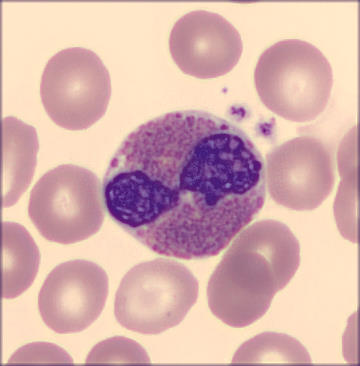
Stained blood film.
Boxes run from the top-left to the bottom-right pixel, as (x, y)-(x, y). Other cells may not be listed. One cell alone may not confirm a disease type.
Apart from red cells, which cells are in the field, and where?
Eosinophil: (100, 108)-(267, 261)